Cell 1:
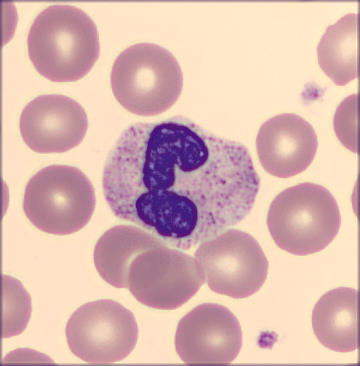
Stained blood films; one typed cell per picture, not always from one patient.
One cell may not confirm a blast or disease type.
Neutrophil.
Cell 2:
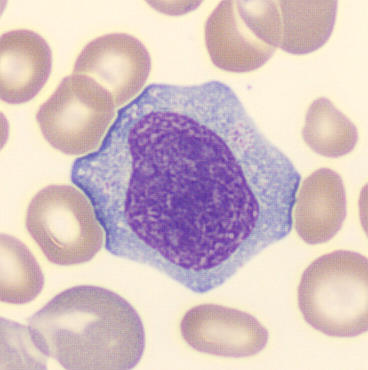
Hyperbasophilic/activated lymphocyte.